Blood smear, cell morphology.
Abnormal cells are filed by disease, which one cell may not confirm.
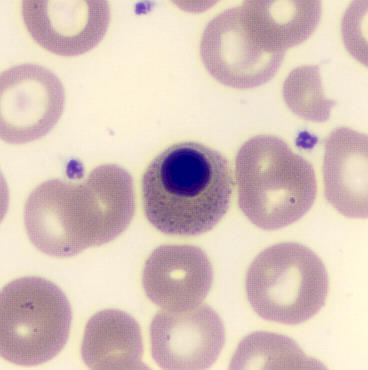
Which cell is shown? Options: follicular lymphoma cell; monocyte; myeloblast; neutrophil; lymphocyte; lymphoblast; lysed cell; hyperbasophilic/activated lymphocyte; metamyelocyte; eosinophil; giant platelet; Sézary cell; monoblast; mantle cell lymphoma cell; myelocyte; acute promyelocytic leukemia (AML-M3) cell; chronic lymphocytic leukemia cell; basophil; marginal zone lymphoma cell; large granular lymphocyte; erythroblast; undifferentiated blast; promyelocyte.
This is an erythroblast.